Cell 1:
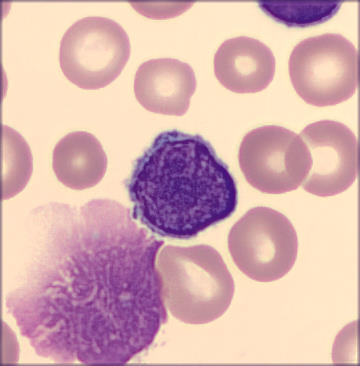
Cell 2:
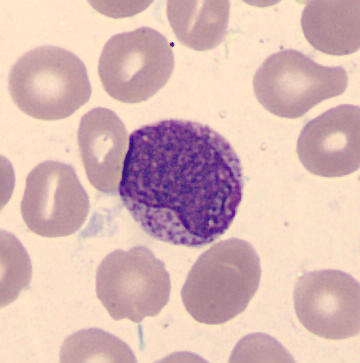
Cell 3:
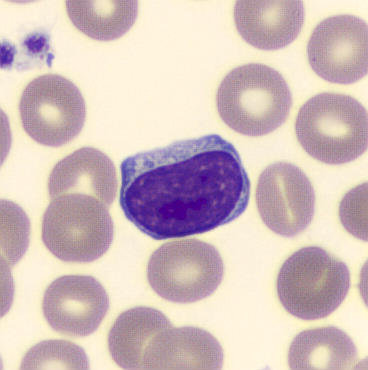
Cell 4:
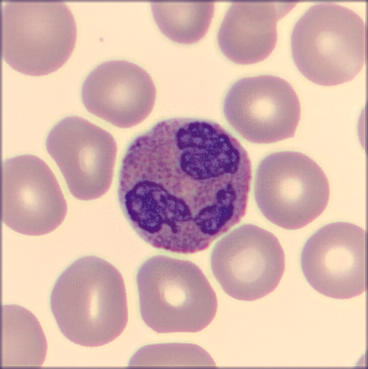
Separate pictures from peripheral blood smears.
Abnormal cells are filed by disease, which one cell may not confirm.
Cell 1: chronic lymphocytic leukemia cell
Cell 2: myelocyte
Cell 3: hyperbasophilic/activated lymphocyte
Cell 4: eosinophil